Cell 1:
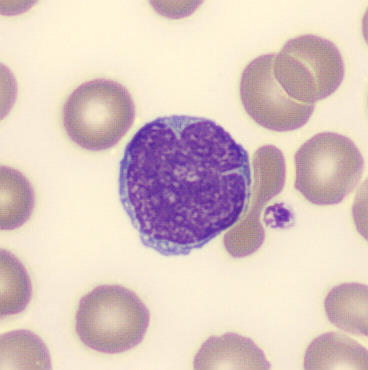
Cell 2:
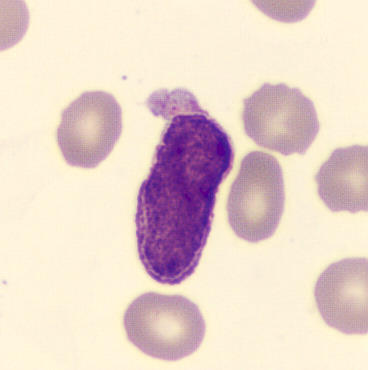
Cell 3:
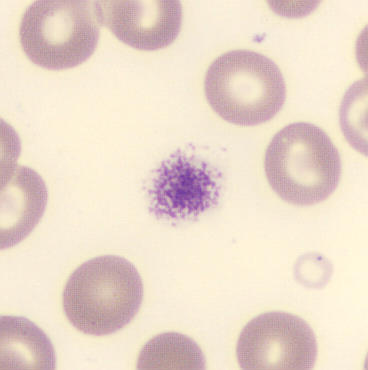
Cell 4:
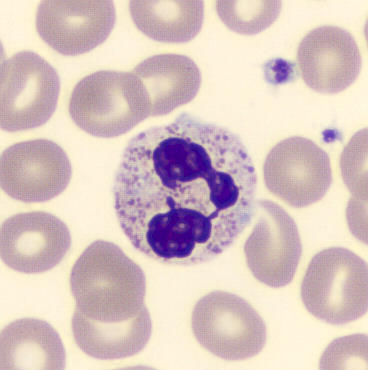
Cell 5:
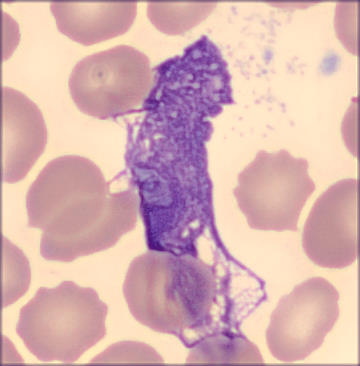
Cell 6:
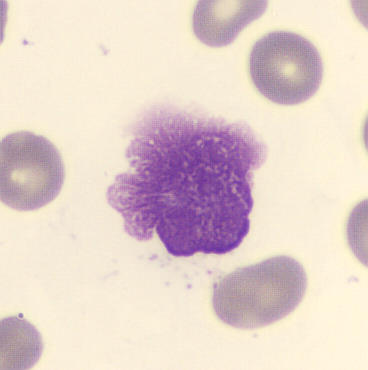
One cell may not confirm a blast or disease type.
Separate pictures from peripheral blood smears.
Cell 1: lymphoblast
Cell 2: acute promyelocytic leukemia (AML-M3) cell
Cell 3: giant platelet
Cell 4: neutrophil
Cell 5: lysed cell
Cell 6: lysed cell